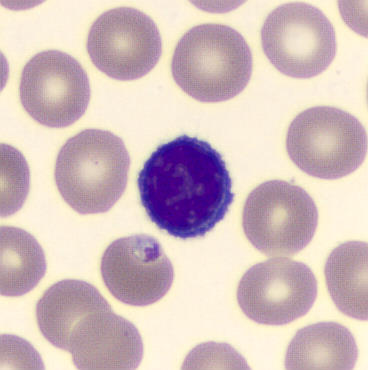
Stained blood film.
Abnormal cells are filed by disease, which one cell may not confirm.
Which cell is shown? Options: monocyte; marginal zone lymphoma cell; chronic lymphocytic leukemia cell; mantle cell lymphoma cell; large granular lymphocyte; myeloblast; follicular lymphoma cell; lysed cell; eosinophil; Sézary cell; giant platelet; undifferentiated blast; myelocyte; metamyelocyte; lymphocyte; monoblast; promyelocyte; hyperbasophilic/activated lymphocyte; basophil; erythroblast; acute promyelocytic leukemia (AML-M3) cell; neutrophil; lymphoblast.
Lymphocyte.